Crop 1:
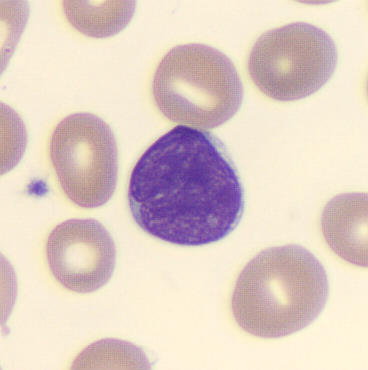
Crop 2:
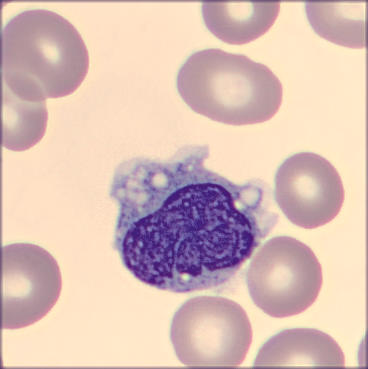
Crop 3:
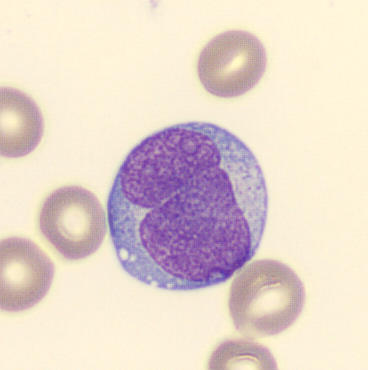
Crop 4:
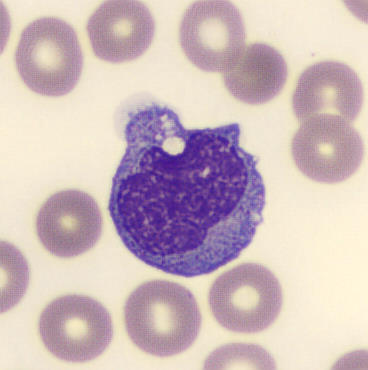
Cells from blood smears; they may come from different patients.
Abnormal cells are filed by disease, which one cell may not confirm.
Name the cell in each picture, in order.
Crop 1: mantle cell lymphoma cell
Crop 2: monocyte
Crop 3: monoblast
Crop 4: monocyte